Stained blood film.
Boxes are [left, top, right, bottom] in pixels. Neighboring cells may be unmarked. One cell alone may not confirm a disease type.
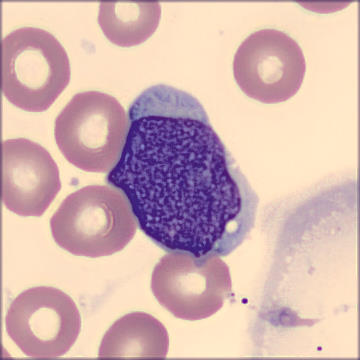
[105, 84, 254, 263]: undifferentiated blast